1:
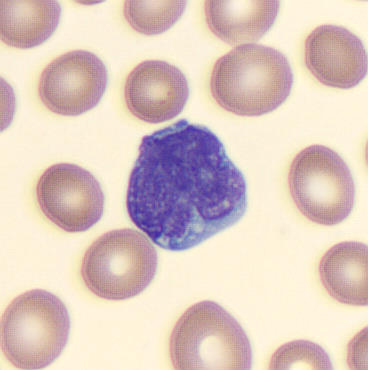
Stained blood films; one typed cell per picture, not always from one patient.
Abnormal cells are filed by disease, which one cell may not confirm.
Lymphoblast.
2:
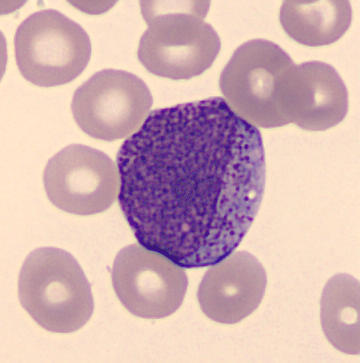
Myelocyte.
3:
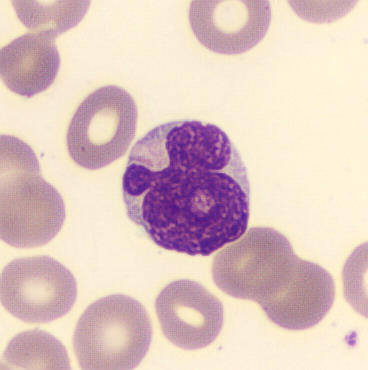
Myeloblast.
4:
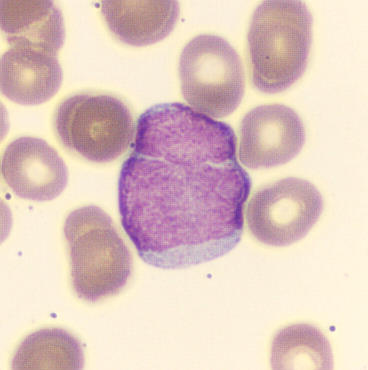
Acute promyelocytic leukemia (AML-M3) cell.